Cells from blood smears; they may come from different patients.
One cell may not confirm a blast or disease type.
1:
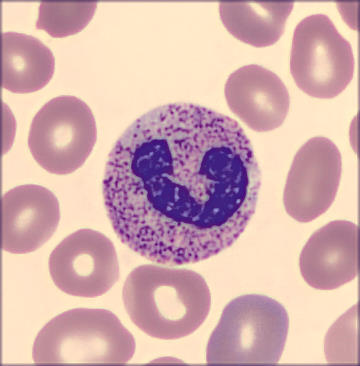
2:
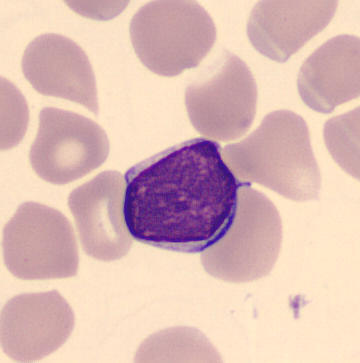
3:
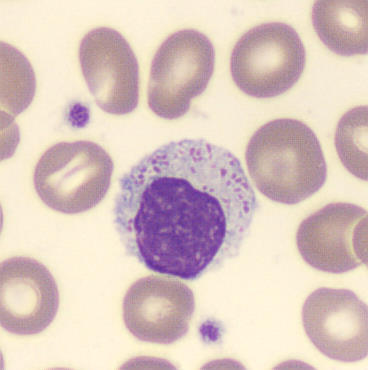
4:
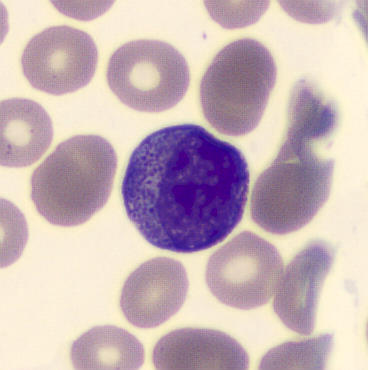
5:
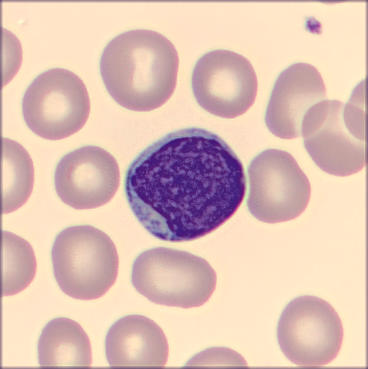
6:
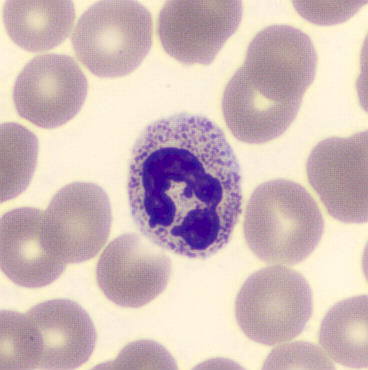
1: neutrophil
2: chronic lymphocytic leukemia cell
3: large granular lymphocyte
4: promyelocyte
5: chronic lymphocytic leukemia cell
6: neutrophil